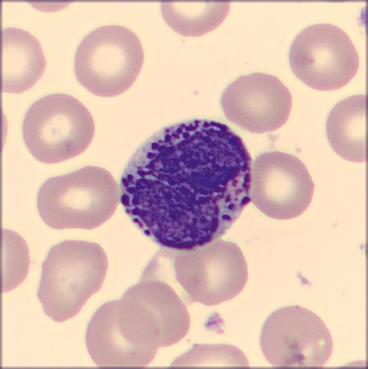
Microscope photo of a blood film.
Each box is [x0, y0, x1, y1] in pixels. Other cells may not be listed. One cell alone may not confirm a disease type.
Basophil: [118, 116, 253, 251]